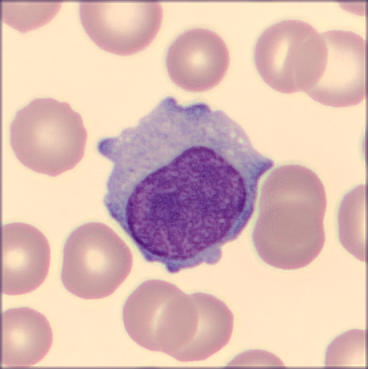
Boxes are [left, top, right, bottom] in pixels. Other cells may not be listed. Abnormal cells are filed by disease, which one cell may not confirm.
Microscope photo of a blood film.
[98, 99, 266, 274]: hyperbasophilic/activated lymphocyte